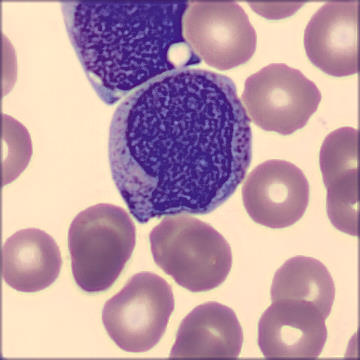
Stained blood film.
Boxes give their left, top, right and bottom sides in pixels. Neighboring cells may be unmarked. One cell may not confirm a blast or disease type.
left=63, top=0, right=174, bottom=83: acute promyelocytic leukemia (AML-M3) cell
left=107, top=69, right=254, bottom=222: acute promyelocytic leukemia (AML-M3) cell